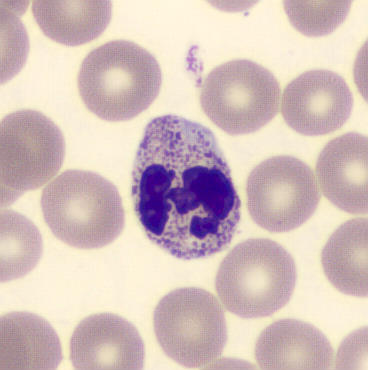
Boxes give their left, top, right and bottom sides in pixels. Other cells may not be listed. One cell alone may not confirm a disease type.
Microscope photo of a blood film.
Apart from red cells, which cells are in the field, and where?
Neutrophil: left=129, top=113, right=243, bottom=262